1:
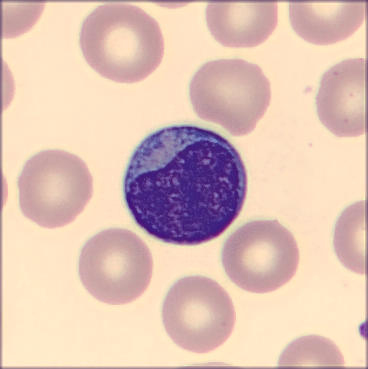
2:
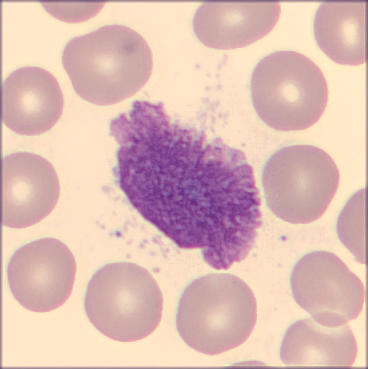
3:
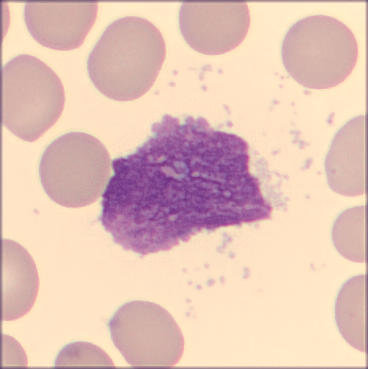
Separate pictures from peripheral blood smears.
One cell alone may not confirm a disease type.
1: chronic lymphocytic leukemia cell
2: lysed cell
3: lysed cell